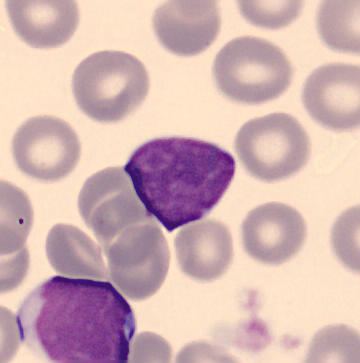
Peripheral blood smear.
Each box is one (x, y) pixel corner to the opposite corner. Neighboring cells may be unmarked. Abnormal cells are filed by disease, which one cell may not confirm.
Follicular lymphoma cell: (22, 276) to (135, 360)
Follicular lymphoma cell: (124, 133) to (236, 230)